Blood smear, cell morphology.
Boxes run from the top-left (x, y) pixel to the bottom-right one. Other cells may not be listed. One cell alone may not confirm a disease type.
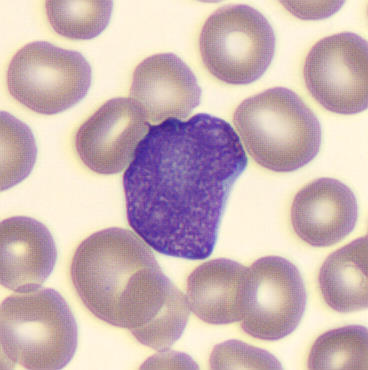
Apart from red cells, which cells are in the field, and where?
Undifferentiated blast: (121, 110) to (250, 260)